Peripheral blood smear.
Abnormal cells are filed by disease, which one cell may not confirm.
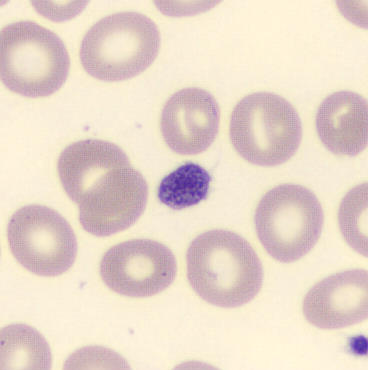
Giant platelet.